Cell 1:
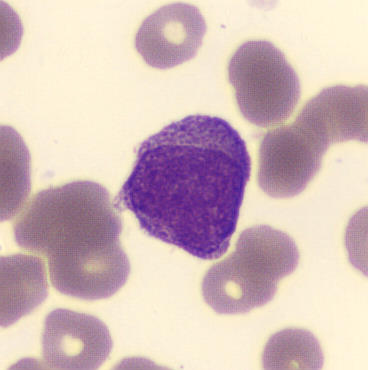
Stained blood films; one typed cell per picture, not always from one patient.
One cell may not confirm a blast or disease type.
Acute promyelocytic leukemia (AML-M3) cell.
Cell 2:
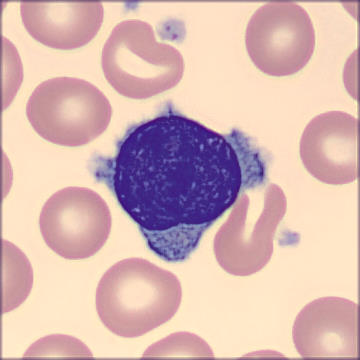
Sézary cell.
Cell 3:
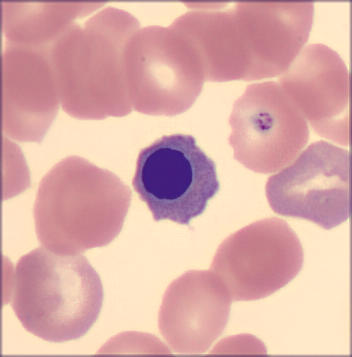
Erythroblast.
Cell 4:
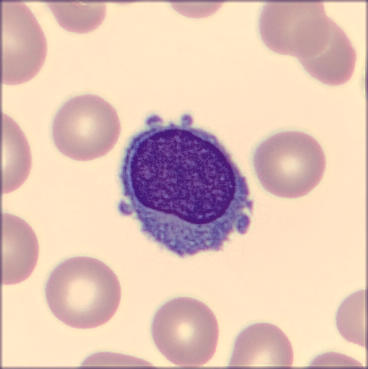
Chronic lymphocytic leukemia cell.
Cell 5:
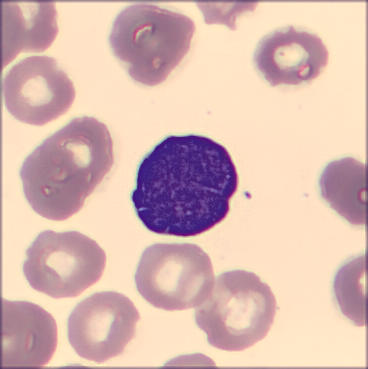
Lymphoblast.
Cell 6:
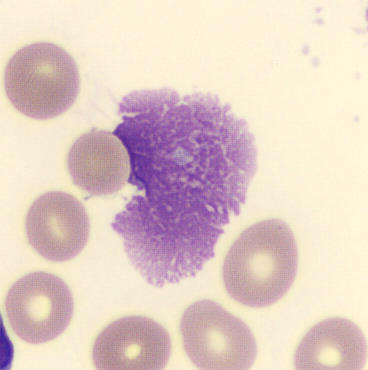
Lysed cell.
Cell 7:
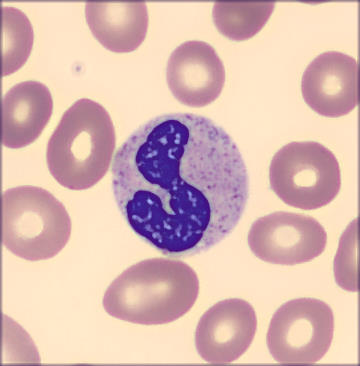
Neutrophil.
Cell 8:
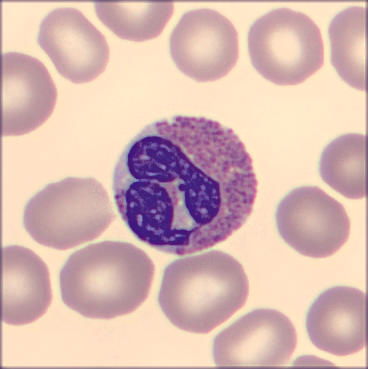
Eosinophil.